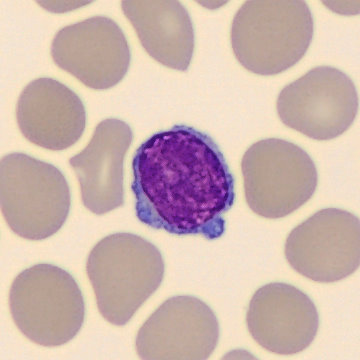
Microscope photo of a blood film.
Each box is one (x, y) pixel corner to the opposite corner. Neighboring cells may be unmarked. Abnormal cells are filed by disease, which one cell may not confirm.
(128, 121) to (237, 239): chronic lymphocytic leukemia cell